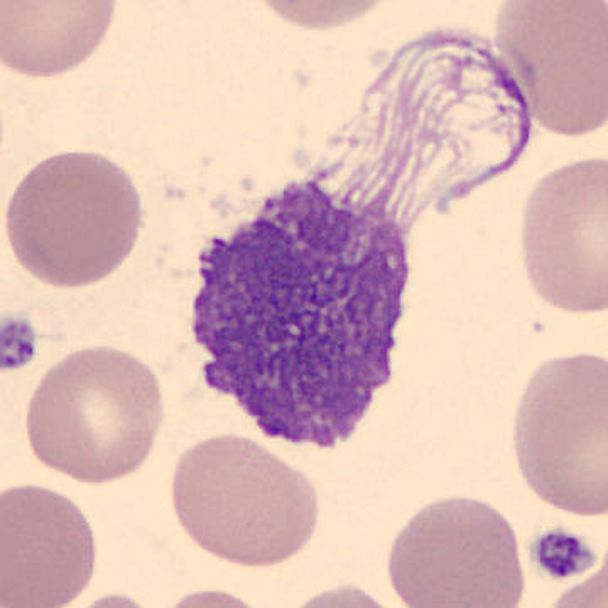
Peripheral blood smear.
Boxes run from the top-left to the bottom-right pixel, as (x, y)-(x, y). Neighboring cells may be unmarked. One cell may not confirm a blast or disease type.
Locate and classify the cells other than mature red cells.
Lysed cell: (187, 179)-(413, 447)